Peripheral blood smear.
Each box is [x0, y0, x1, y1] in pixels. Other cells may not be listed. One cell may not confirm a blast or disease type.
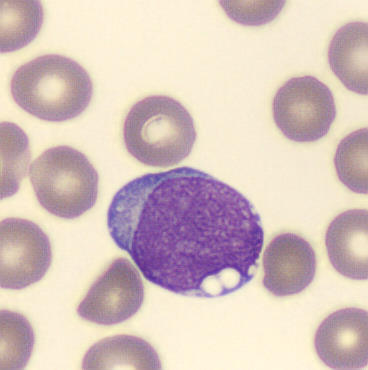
Undifferentiated blast: [105, 162, 266, 299]